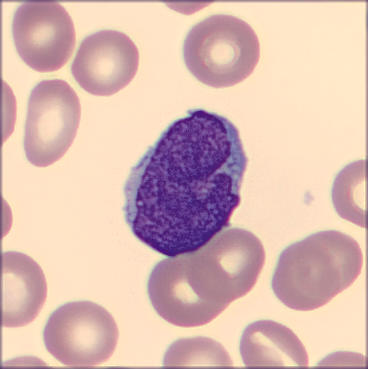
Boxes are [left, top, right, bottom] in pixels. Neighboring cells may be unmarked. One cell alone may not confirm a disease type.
Stained blood film.
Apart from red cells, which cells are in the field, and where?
Lymphoblast: [122, 105, 248, 258]